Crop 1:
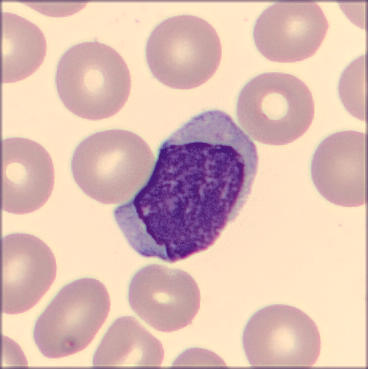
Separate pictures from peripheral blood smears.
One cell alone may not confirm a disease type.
Chronic lymphocytic leukemia cell.
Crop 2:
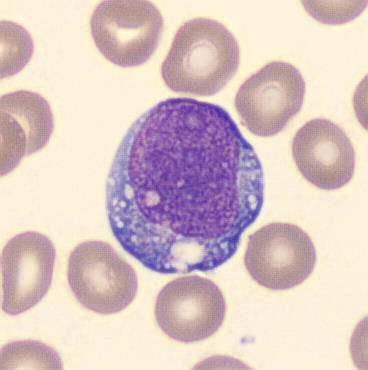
Monoblast.
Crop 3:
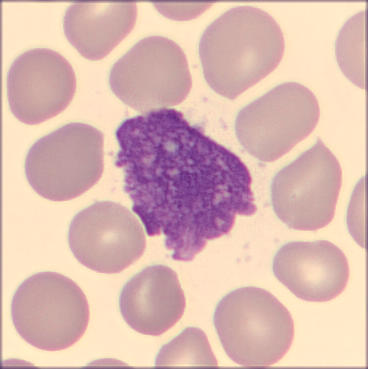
Lysed cell.
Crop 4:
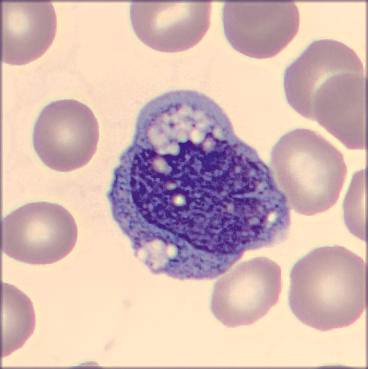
Monocyte.